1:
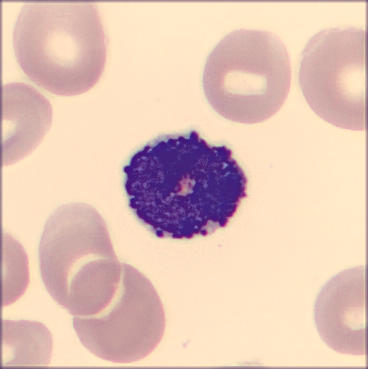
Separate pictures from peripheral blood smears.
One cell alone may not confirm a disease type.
Basophil.
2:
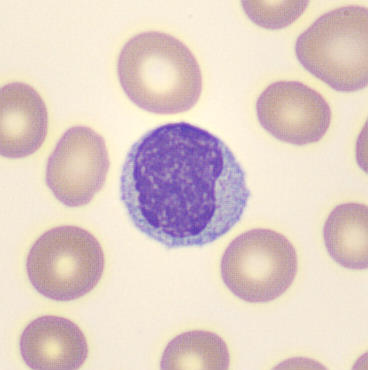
Lymphocyte.
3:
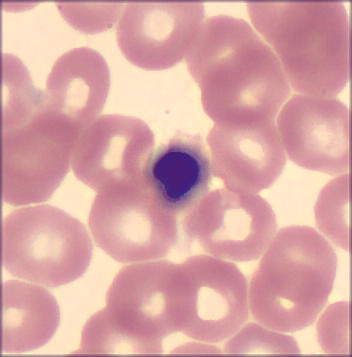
Erythroblast.